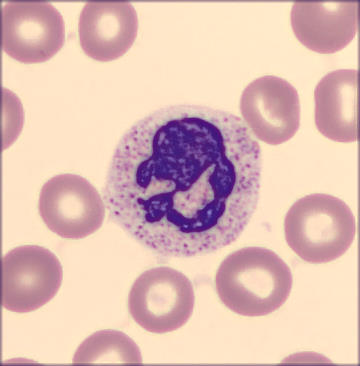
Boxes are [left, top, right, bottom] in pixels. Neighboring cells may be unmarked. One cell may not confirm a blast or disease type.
Stained blood film.
[103, 100, 261, 258]: neutrophil